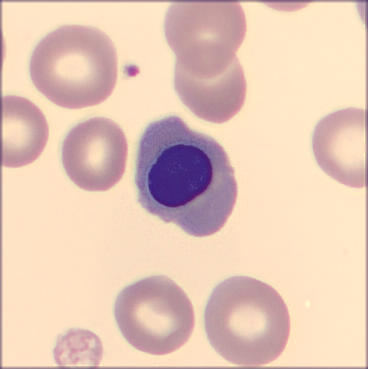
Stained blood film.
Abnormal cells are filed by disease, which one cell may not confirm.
The cell is an erythroblast.